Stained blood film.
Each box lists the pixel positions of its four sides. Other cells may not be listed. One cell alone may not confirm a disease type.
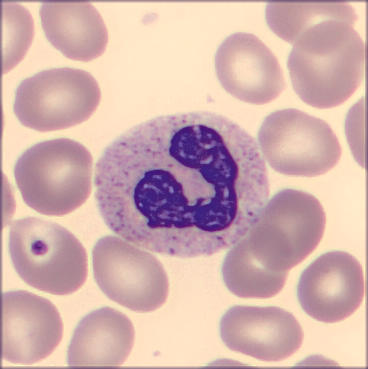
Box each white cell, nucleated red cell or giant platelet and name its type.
Neutrophil: left=95, top=107, right=268, bottom=259